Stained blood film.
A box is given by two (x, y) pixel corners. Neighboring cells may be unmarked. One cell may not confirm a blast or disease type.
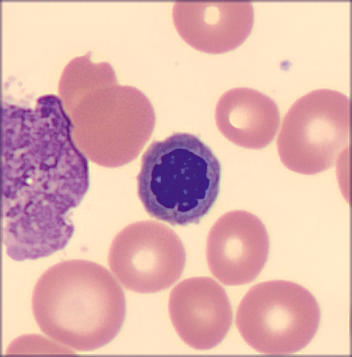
Lysed cell: (0, 71)-(72, 268)
Erythroblast: (138, 131)-(222, 225)